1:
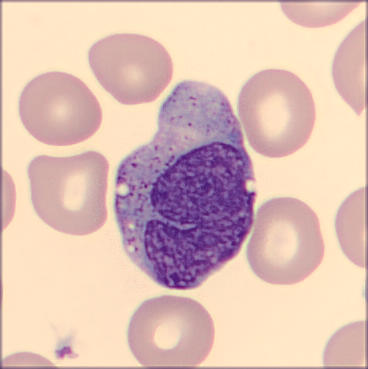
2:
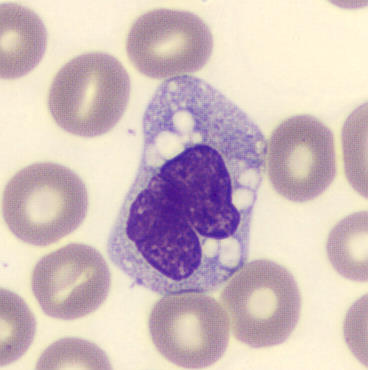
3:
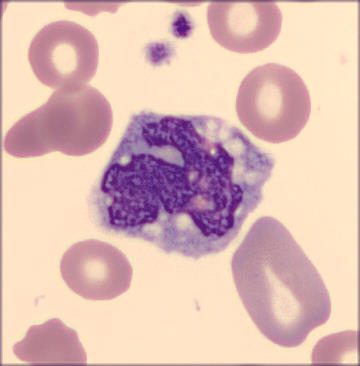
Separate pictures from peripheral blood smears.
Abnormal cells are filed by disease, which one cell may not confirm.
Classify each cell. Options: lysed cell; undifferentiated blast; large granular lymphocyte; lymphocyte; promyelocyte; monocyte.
1: monocyte
2: monocyte
3: monocyte